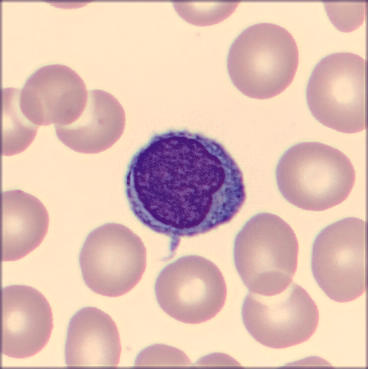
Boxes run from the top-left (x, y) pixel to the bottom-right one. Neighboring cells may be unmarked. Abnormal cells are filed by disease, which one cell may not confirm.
Blood smear, cell morphology.
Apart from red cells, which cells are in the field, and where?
Lymphocyte: (123, 126) to (246, 238)